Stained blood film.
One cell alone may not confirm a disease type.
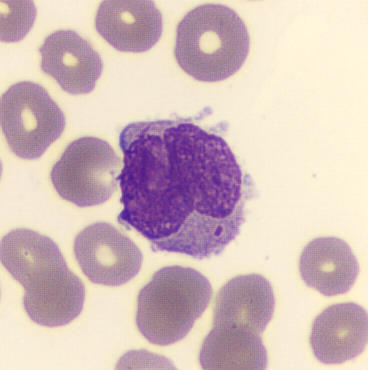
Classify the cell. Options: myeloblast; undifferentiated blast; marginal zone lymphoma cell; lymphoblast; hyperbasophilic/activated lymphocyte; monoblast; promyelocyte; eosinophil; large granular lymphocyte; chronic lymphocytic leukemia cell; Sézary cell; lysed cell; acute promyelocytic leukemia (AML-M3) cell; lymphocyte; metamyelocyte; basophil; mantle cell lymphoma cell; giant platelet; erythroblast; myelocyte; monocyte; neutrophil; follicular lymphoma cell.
Acute promyelocytic leukemia (AML-M3) cell.